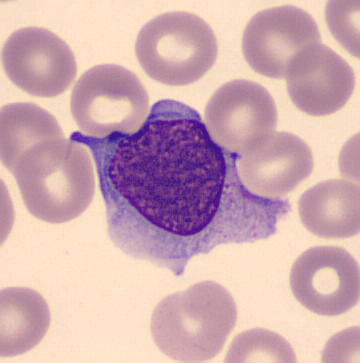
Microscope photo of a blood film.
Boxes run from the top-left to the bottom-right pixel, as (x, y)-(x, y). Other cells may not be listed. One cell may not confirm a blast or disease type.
Hyperbasophilic/activated lymphocyte: (92, 97)-(284, 275)